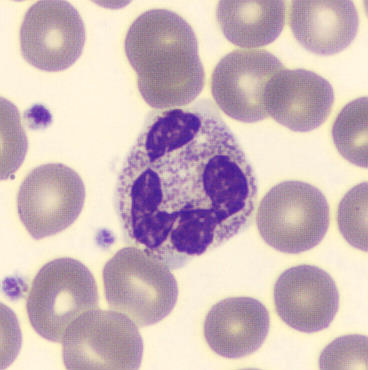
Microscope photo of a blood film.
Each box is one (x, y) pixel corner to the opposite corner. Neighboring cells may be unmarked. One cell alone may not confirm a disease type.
Neutrophil: (113, 105) to (259, 269)